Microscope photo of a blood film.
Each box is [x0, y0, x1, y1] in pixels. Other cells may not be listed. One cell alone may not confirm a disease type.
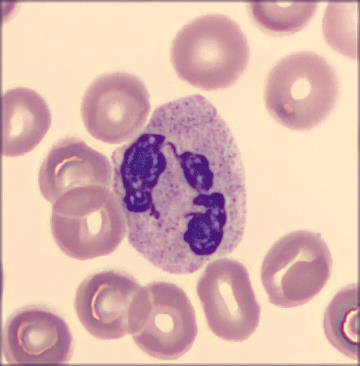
[109, 96, 249, 275]: neutrophil